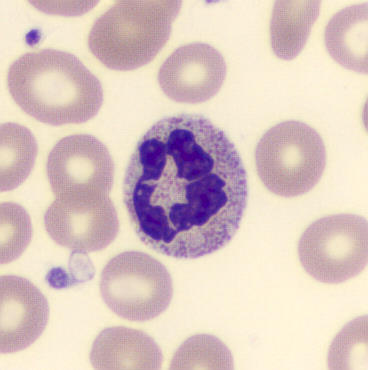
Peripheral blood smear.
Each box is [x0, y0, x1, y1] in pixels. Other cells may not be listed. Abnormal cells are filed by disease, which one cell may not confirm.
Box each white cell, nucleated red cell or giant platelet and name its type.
Neutrophil: [122, 110, 251, 262]